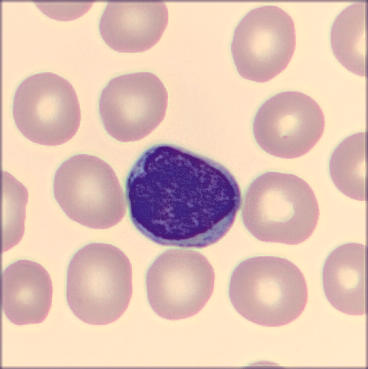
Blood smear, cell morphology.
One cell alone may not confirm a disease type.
Chronic lymphocytic leukemia cell.